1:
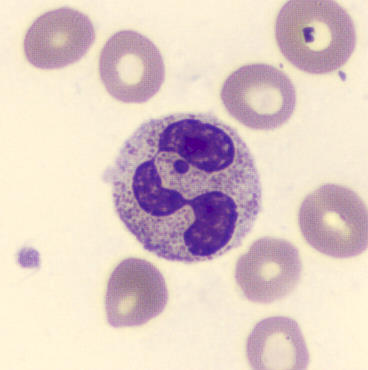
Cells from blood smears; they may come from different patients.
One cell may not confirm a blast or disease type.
Neutrophil.
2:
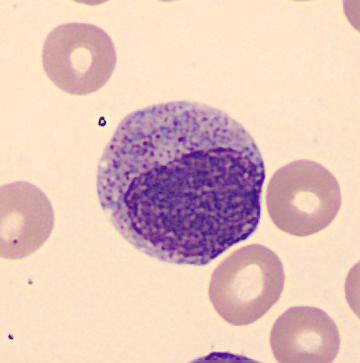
Promyelocyte.
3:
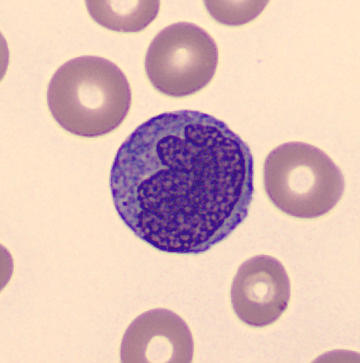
Monoblast.
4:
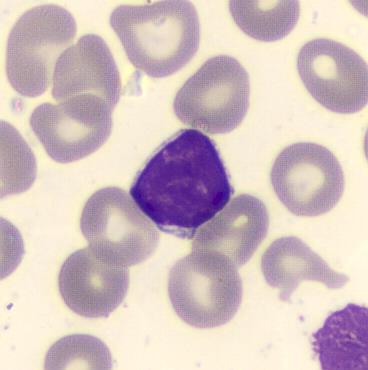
Chronic lymphocytic leukemia cell.
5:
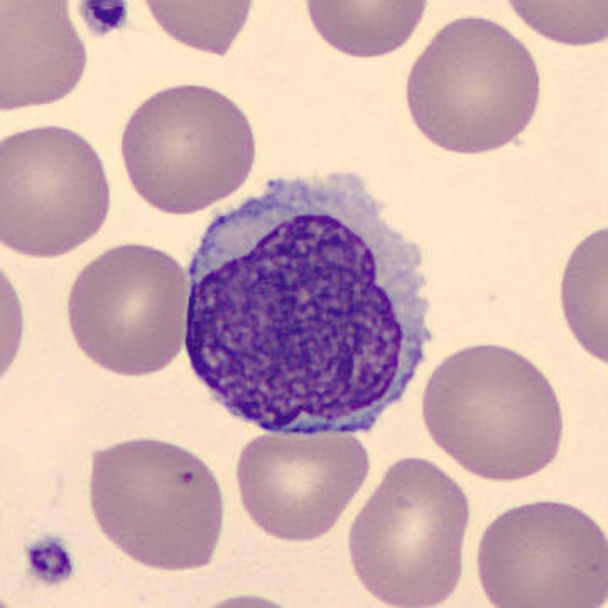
Marginal zone lymphoma cell.
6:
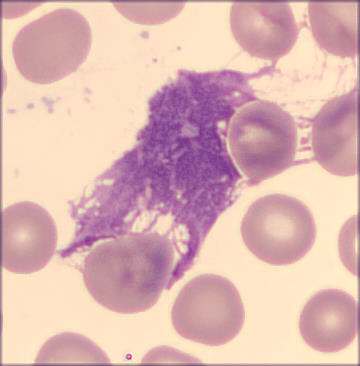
Lysed cell.